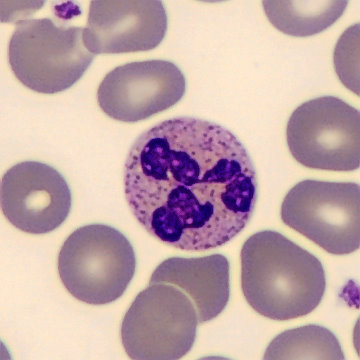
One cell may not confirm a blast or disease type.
Peripheral blood smear.
Neutrophil.